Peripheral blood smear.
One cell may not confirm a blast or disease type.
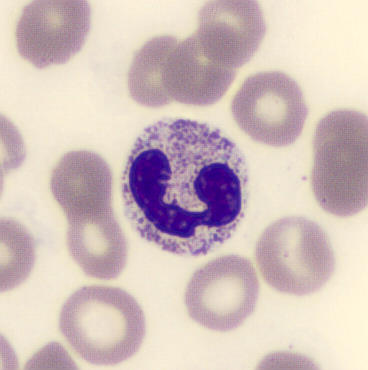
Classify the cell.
The cell is a neutrophil.